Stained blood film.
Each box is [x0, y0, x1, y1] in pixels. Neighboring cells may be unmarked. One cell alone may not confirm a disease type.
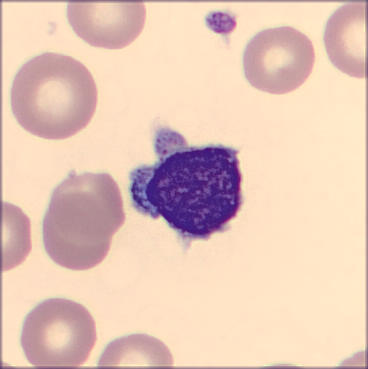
Chronic lymphocytic leukemia cell: [129, 127, 243, 242]